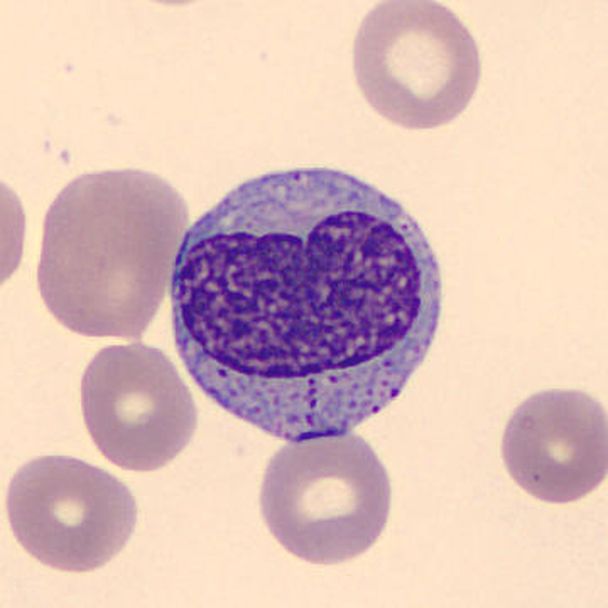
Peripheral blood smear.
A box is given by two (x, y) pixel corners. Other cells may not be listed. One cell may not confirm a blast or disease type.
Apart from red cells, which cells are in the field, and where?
Monoblast: (168, 164)-(447, 444)